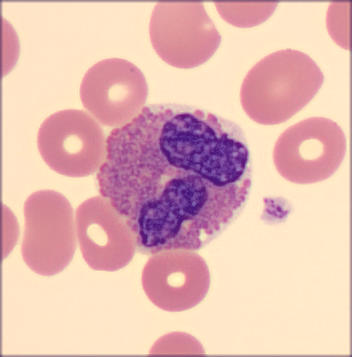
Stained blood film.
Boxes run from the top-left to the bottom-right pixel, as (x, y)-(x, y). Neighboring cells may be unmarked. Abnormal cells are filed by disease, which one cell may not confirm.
Eosinophil: (97, 98)-(253, 254)